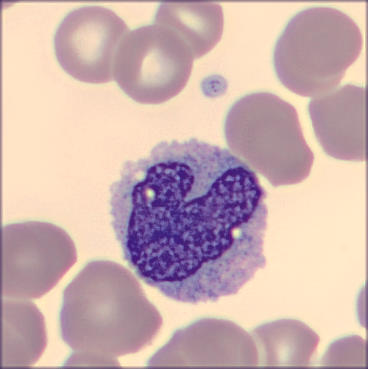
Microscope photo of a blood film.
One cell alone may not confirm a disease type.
This is a monocyte.